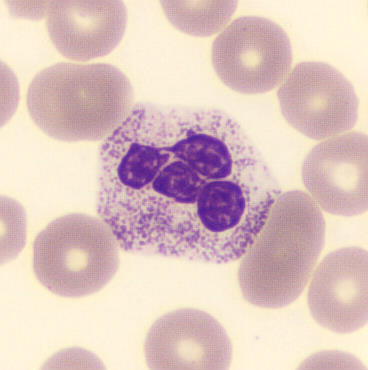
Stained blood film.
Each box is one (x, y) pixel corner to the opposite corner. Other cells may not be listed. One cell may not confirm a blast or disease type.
Neutrophil: (95, 98) to (279, 267)